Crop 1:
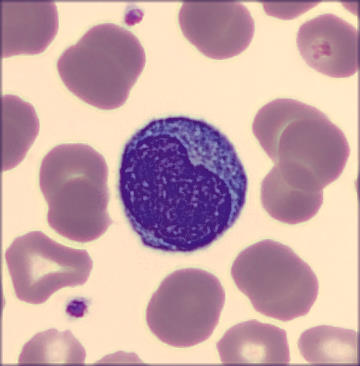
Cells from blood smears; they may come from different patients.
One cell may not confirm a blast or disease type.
Hyperbasophilic/activated lymphocyte.
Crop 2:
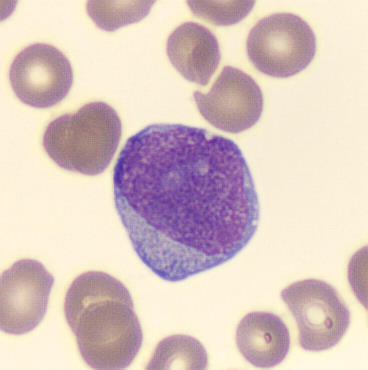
Undifferentiated blast.
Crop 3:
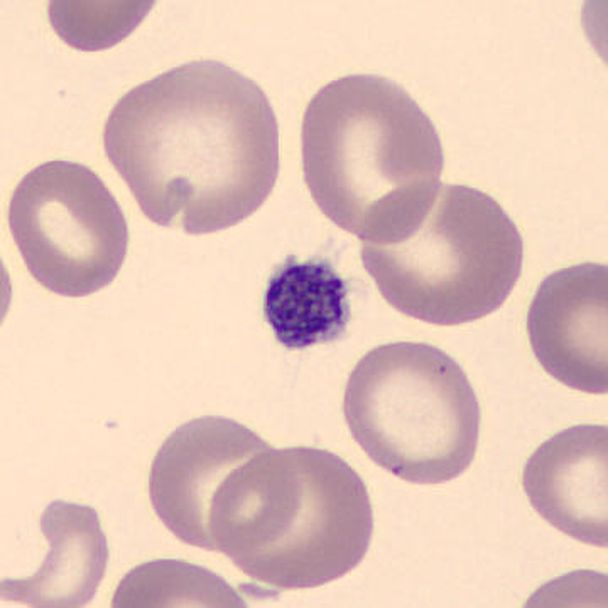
Giant platelet.
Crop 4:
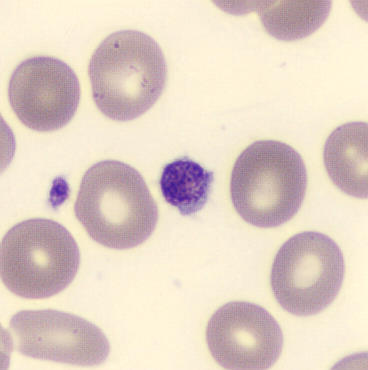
Giant platelet.